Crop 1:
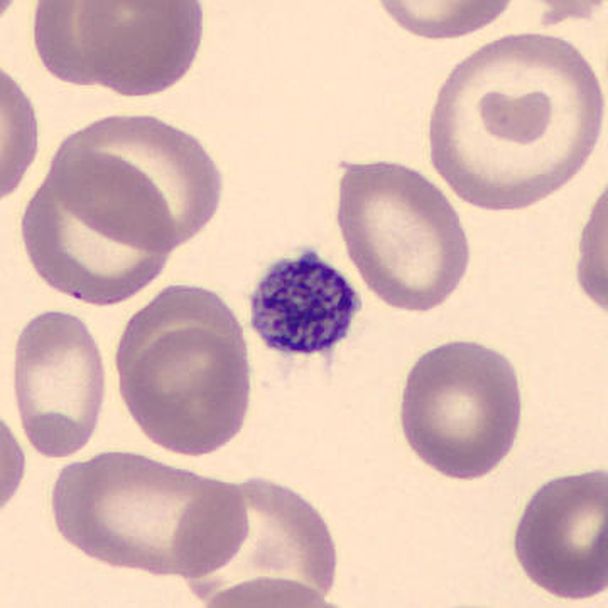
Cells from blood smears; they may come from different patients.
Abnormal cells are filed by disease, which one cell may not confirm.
Giant platelet.
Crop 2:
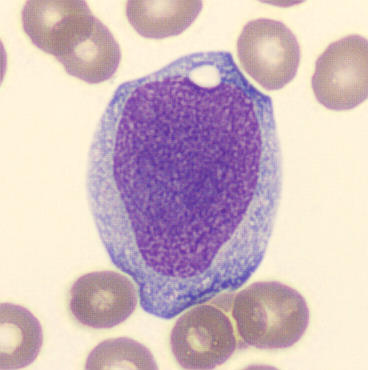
Monoblast.
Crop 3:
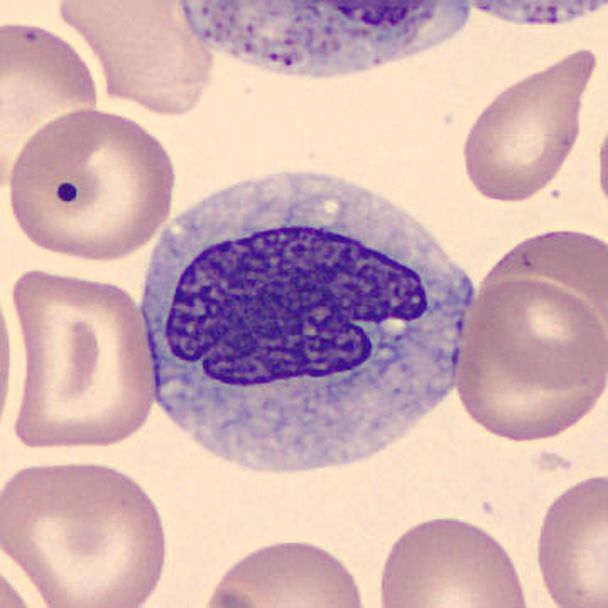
Monocyte.
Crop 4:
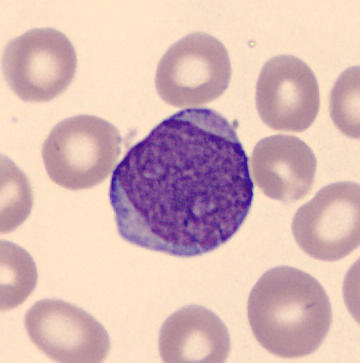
Lymphoblast.